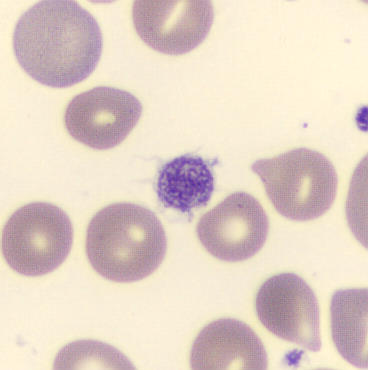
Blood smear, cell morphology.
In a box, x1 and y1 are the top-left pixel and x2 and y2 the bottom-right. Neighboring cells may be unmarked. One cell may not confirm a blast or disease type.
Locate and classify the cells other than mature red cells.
Giant platelet: x1=132 y1=147 x2=226 y2=210